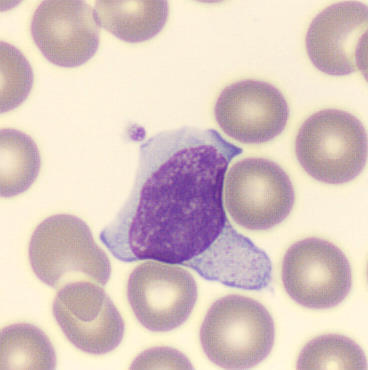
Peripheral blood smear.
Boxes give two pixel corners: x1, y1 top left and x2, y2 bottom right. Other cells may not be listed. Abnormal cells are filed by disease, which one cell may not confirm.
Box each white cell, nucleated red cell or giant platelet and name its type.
Large granular lymphocyte: x1=99 y1=123 x2=241 y2=265